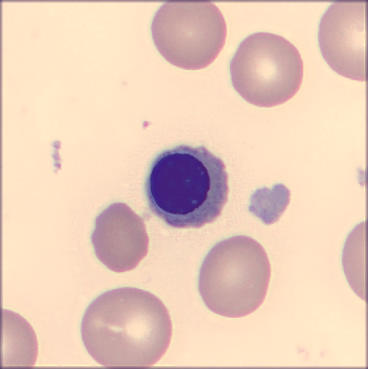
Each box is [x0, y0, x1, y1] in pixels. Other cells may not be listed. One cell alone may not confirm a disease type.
Microscope photo of a blood film.
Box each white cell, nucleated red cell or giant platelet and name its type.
Erythroblast: [142, 141, 230, 229]